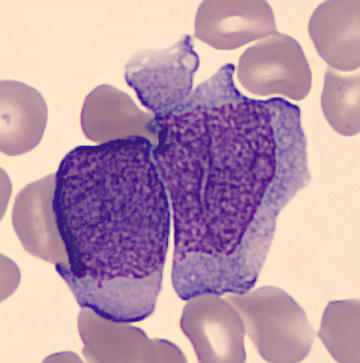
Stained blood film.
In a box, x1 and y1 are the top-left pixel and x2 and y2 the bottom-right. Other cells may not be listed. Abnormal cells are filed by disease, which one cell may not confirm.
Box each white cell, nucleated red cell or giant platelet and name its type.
Myeloblast: x1=45 y1=136 x2=174 y2=325
Myeloblast: x1=151 y1=65 x2=308 y2=299